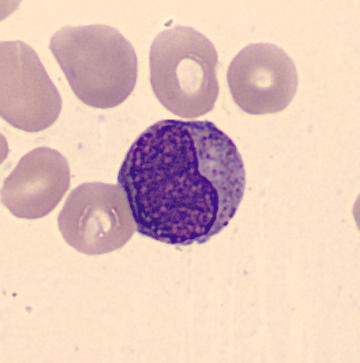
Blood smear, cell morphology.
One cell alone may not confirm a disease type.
Myelocyte.